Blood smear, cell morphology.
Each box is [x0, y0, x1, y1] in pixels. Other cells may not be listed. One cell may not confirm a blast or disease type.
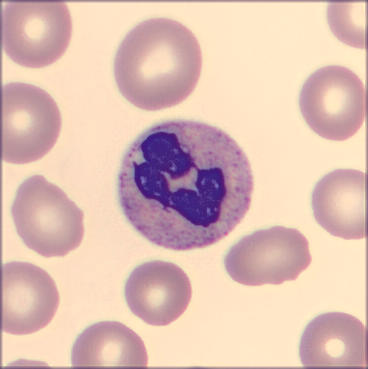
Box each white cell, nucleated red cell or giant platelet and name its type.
Neutrophil: [116, 116, 254, 251]